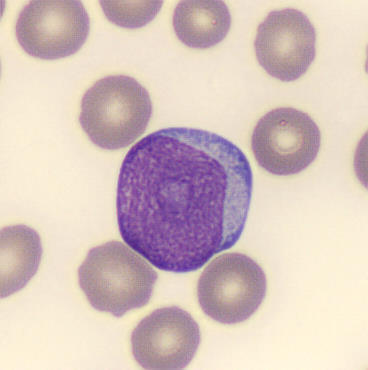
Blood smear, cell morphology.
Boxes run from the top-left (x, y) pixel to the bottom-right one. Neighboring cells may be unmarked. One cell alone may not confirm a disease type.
(112, 123) to (254, 274): undifferentiated blast